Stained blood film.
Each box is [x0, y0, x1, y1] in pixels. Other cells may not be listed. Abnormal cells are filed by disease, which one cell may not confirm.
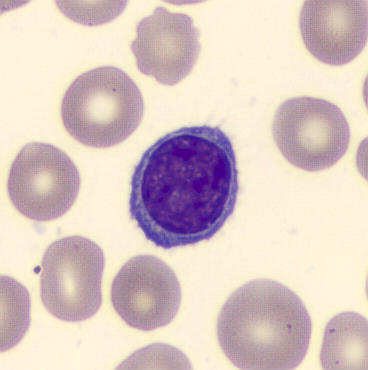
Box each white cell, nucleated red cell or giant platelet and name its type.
Lymphocyte: [127, 122, 242, 250]